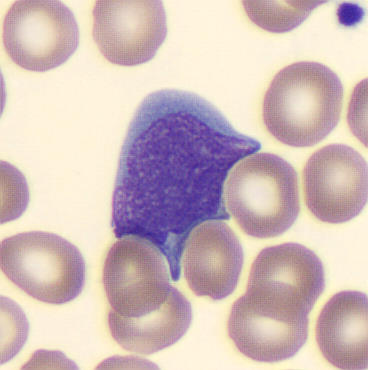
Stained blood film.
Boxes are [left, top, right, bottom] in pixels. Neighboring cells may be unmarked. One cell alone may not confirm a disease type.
Undifferentiated blast: [107, 87, 258, 256]